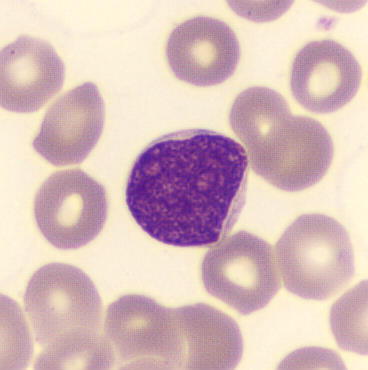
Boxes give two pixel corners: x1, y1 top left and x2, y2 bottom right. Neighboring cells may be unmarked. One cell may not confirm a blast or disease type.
Stained blood film.
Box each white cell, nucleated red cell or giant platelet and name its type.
Myeloblast: x1=125 y1=125 x2=247 y2=249